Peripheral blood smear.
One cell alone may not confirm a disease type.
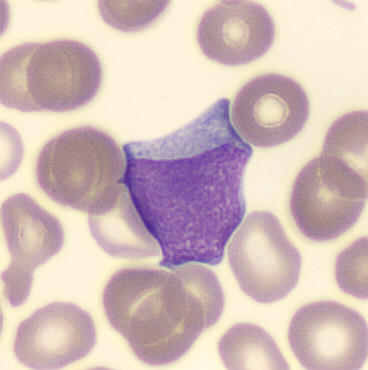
Classified as an undifferentiated blast.